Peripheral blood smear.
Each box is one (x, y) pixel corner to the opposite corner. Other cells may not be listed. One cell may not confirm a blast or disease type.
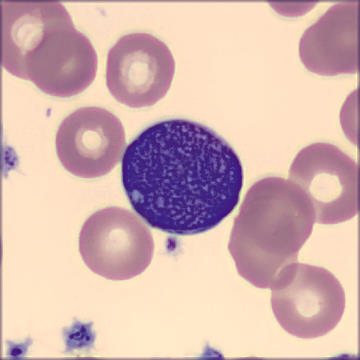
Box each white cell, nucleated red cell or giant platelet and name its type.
Undifferentiated blast: (120, 115) to (244, 235)